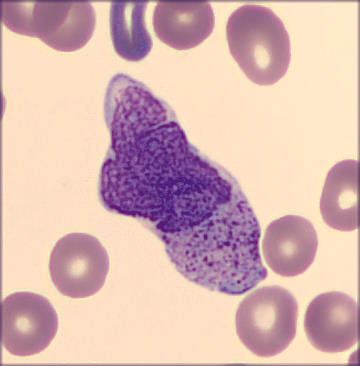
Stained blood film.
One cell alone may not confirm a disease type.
The cell is a myeloblast.